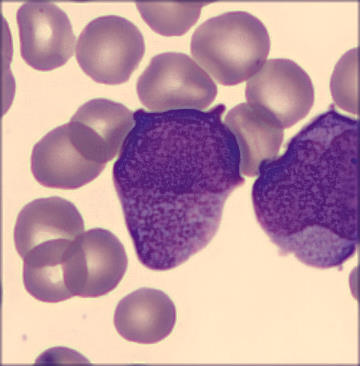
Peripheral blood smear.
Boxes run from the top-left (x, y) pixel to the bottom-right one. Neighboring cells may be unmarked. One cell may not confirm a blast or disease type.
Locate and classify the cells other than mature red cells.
Acute promyelocytic leukemia (AML-M3) cell: (108, 104) to (243, 271)
Acute promyelocytic leukemia (AML-M3) cell: (249, 109) to (359, 269)